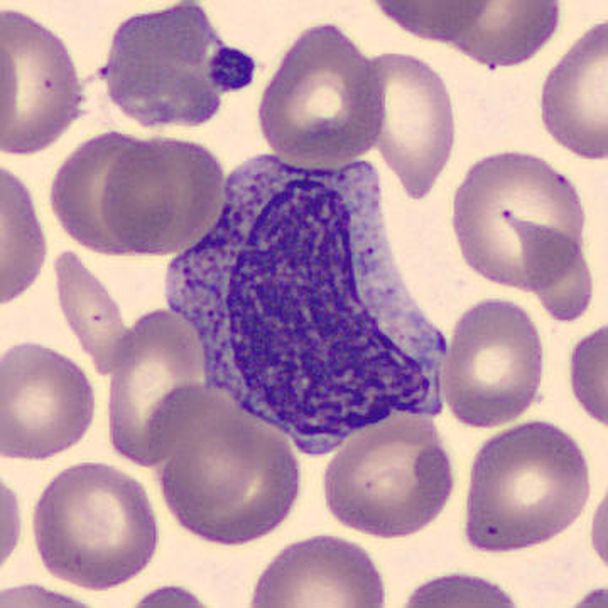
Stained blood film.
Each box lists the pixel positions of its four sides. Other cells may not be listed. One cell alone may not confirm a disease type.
Myelocyte: left=163, top=145, right=444, bottom=456